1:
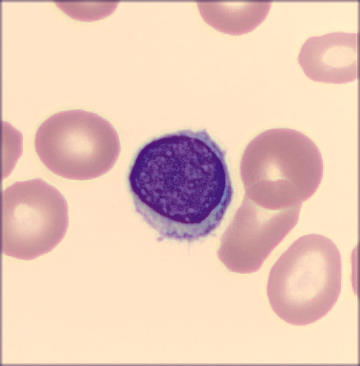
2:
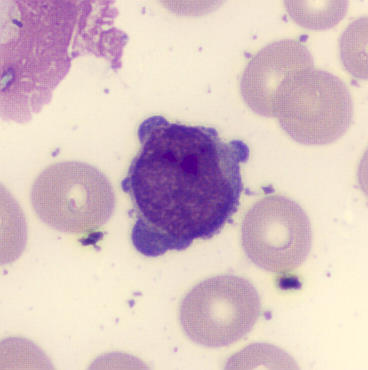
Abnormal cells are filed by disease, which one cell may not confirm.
Stained blood films; one typed cell per picture, not always from one patient.
1: lymphocyte
2: lymphoblast